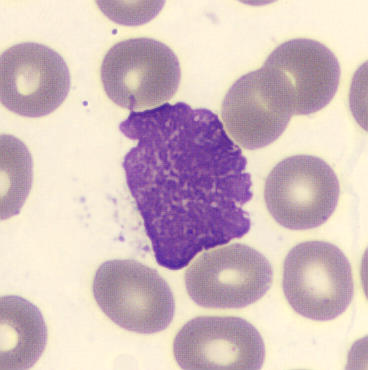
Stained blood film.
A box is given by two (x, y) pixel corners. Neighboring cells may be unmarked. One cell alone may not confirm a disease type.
(119, 100)-(255, 270): lysed cell